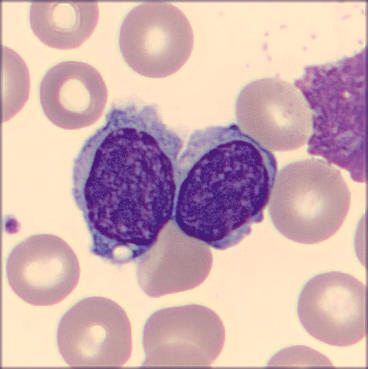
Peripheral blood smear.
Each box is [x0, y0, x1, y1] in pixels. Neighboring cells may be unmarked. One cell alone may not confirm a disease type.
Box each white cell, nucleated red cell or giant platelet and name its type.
Chronic lymphocytic leukemia cell: [71, 102, 182, 266]
Chronic lymphocytic leukemia cell: [172, 121, 276, 250]
Lysed cell: [299, 36, 368, 169]
3 cells are marked: chronic lymphocytic leukemia cell (2) and lysed cell (1).